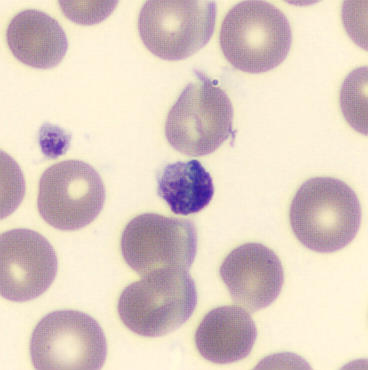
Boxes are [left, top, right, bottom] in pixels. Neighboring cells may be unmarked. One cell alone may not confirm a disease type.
Peripheral blood smear.
Giant platelet: [155, 159, 214, 215]